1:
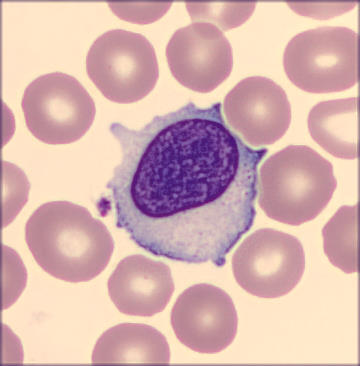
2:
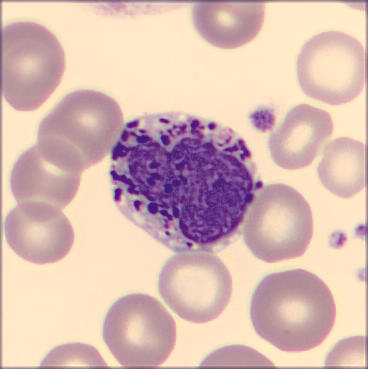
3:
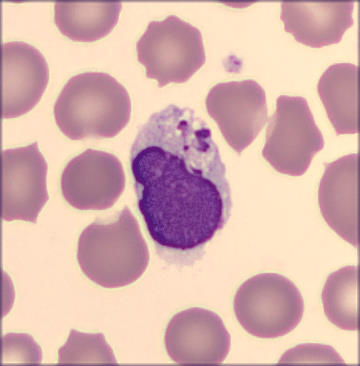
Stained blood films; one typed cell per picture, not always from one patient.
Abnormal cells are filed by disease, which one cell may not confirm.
1: hyperbasophilic/activated lymphocyte
2: basophil
3: large granular lymphocyte